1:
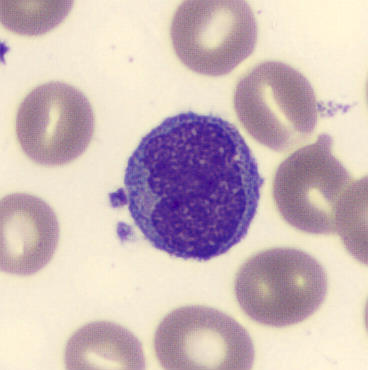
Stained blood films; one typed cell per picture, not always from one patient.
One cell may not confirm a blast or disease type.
Monocyte.
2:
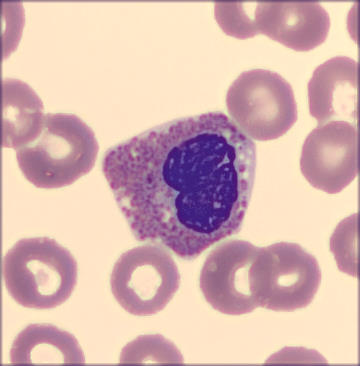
Eosinophil.
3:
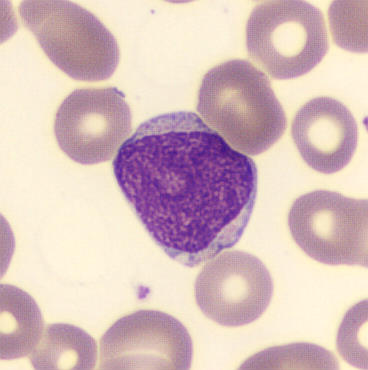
Myeloblast.
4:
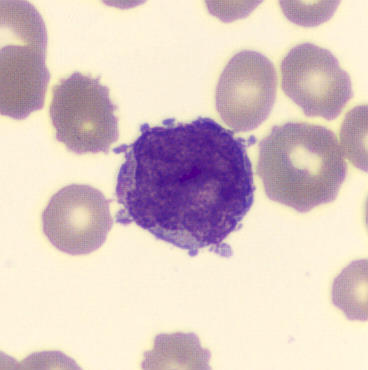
Acute promyelocytic leukemia (AML-M3) cell.
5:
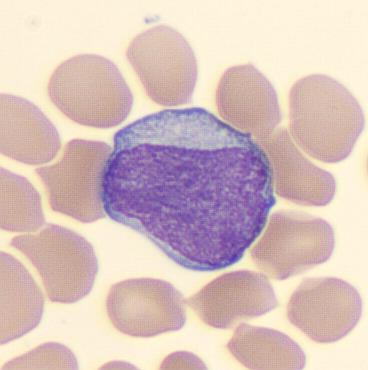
Myeloblast.
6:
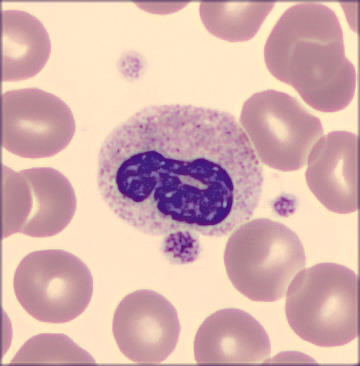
Neutrophil.